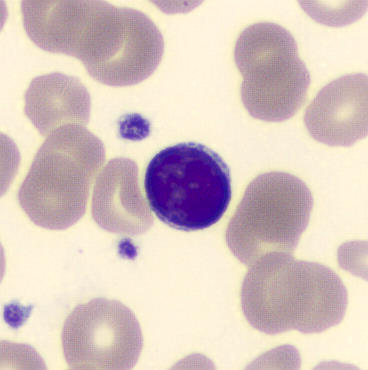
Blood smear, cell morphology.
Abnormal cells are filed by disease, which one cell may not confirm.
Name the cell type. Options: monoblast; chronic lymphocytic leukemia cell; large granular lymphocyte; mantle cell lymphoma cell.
Chronic lymphocytic leukemia cell.